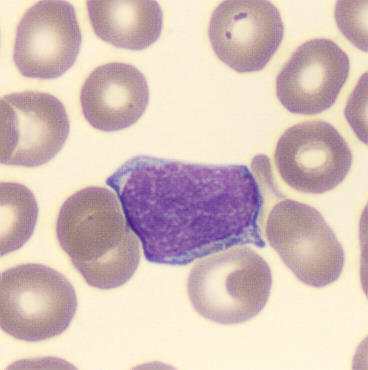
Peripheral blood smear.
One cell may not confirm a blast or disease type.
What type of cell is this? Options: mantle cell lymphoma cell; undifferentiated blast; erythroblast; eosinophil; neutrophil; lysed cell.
Undifferentiated blast.